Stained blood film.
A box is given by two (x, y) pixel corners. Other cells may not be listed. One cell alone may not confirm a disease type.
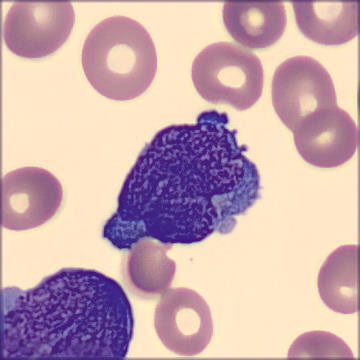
Acute promyelocytic leukemia (AML-M3) cell: (27, 279)-(183, 360)
Acute promyelocytic leukemia (AML-M3) cell: (102, 109)-(264, 249)